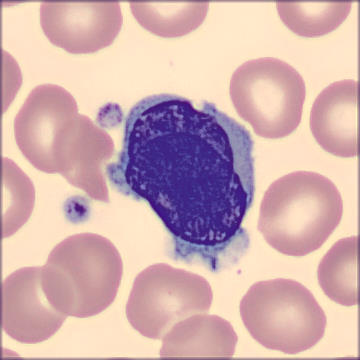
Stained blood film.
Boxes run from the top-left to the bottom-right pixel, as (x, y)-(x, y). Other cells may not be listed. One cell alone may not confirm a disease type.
(113, 92)-(255, 272): Sézary cell